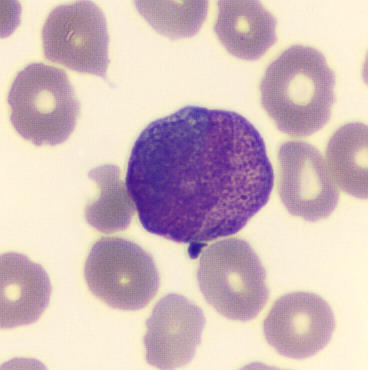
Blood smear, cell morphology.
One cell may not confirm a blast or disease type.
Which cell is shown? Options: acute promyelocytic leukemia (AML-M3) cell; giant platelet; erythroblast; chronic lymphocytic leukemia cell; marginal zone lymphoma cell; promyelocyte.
This is an acute promyelocytic leukemia (AML-M3) cell.